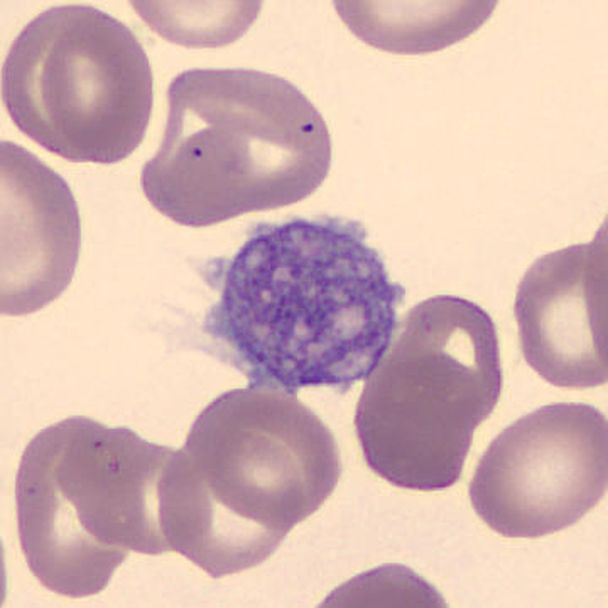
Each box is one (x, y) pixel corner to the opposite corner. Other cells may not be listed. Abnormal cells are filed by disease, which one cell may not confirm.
Peripheral blood smear.
Giant platelet: (207, 212) to (402, 398)